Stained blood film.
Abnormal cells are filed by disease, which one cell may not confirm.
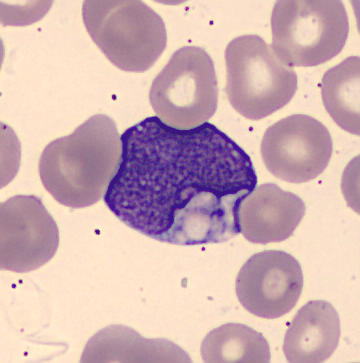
Classified as a myeloblast.